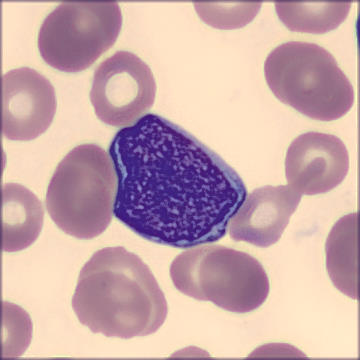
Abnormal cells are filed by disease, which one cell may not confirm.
Microscope photo of a blood film.
Classified as an undifferentiated blast.